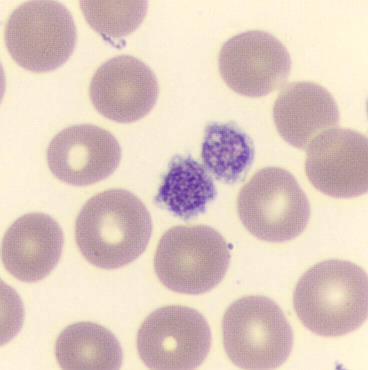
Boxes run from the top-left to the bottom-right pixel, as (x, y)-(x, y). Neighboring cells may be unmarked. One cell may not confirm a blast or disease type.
Blood smear, cell morphology.
Giant platelet: (153, 155)-(216, 220)
Giant platelet: (196, 111)-(259, 193)